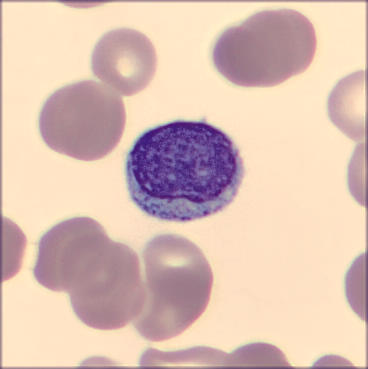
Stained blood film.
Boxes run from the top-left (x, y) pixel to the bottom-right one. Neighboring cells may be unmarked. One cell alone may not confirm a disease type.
Large granular lymphocyte: (123, 117) to (245, 223)